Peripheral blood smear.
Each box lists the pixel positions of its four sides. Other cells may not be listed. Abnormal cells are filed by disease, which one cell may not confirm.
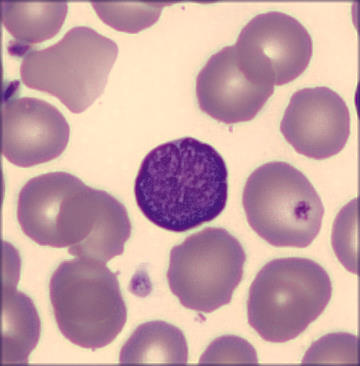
left=132, top=134, right=229, bottom=233: follicular lymphoma cell